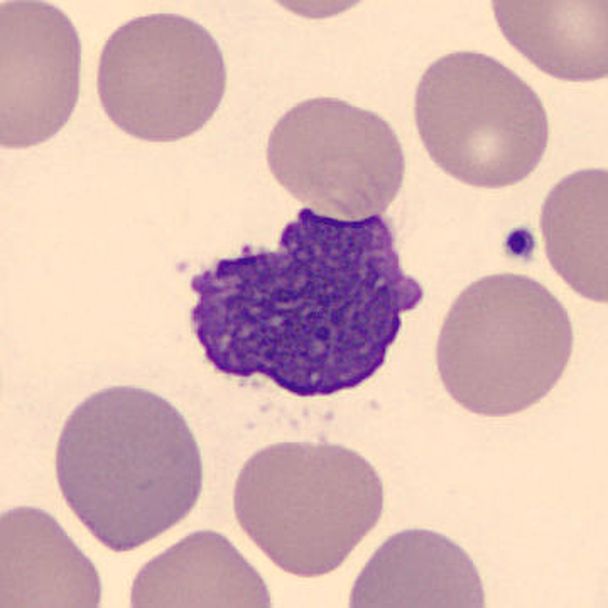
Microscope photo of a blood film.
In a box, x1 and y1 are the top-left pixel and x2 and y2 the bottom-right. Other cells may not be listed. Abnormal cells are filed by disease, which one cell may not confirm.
x1=191 y1=203 x2=418 y2=400: lysed cell